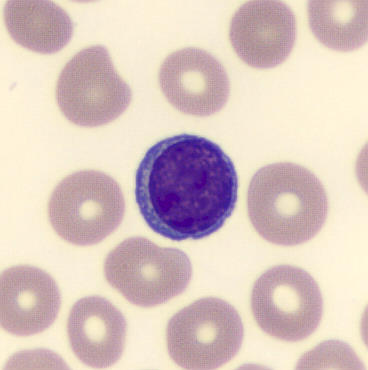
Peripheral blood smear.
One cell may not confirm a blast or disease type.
Classified as a lymphocyte.